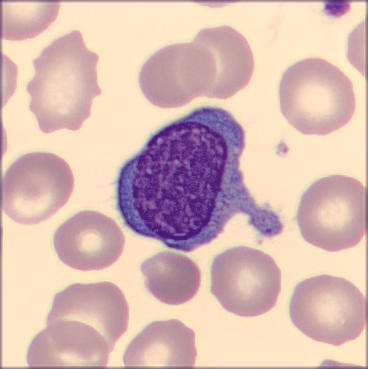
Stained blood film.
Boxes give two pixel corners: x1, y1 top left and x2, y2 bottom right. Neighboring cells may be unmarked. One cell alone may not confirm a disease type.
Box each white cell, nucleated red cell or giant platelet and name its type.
Hyperbasophilic/activated lymphocyte: x1=114 y1=105 x2=248 y2=252